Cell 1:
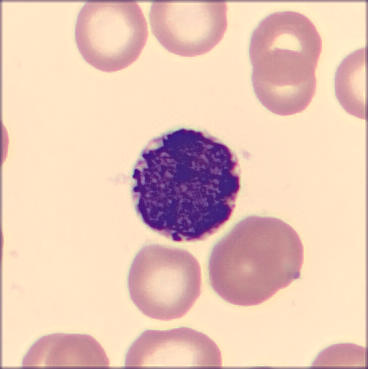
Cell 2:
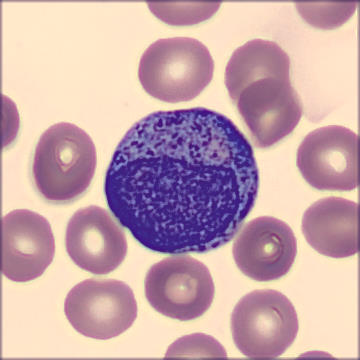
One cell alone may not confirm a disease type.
Cells from blood smears; they may come from different patients.
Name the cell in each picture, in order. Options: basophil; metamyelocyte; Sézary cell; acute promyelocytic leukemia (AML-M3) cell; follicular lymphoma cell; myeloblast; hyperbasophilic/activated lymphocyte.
Cell 1: basophil
Cell 2: acute promyelocytic leukemia (AML-M3) cell